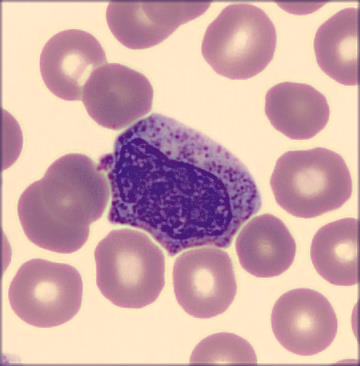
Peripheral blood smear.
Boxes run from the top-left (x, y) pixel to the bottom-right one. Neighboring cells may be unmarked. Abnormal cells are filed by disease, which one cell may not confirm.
(101, 113) to (260, 256): myelocyte